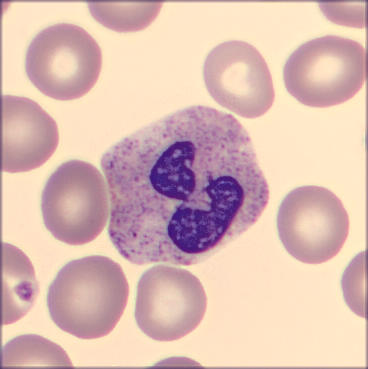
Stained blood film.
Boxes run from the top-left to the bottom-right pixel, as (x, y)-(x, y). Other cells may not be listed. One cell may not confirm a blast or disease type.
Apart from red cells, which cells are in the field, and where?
Neutrophil: (99, 104)-(269, 269)